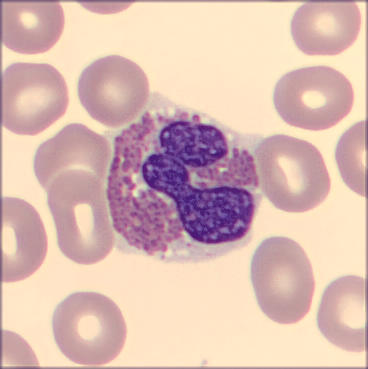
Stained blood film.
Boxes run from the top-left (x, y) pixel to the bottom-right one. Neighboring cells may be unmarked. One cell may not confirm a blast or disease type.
(102, 91) to (260, 265): eosinophil